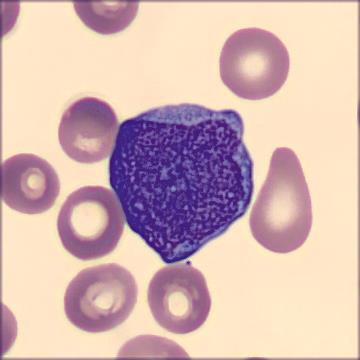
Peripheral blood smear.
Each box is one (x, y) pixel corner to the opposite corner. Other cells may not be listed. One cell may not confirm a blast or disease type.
(106, 102) to (255, 263): acute promyelocytic leukemia (AML-M3) cell